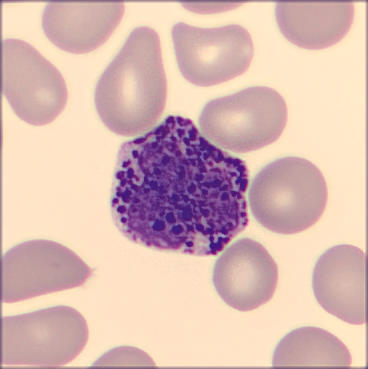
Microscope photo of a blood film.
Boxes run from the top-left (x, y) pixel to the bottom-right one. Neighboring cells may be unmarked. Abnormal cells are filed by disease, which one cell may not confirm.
Basophil: (106, 115) to (249, 259)